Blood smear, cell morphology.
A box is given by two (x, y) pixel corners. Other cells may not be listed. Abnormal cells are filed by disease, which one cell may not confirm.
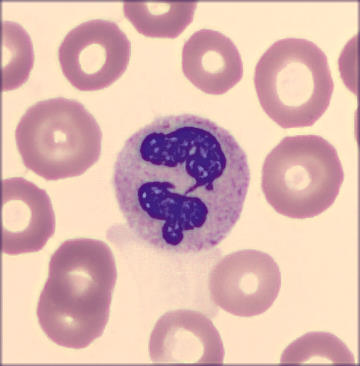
Neutrophil: (111, 113)-(251, 257)